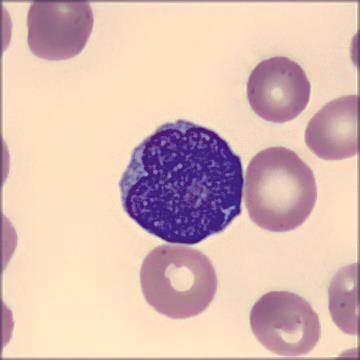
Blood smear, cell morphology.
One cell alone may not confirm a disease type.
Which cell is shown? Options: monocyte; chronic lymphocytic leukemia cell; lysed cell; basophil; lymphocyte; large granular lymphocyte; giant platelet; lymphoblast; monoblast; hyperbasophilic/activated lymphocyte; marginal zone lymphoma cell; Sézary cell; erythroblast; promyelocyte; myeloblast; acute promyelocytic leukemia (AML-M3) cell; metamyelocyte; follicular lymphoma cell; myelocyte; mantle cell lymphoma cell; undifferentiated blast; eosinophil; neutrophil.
This is an undifferentiated blast.